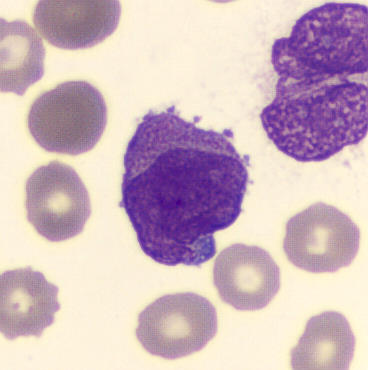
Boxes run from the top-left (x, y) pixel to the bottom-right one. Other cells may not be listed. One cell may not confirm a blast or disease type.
Blood smear, cell morphology.
(117, 107) to (253, 268): acute promyelocytic leukemia (AML-M3) cell